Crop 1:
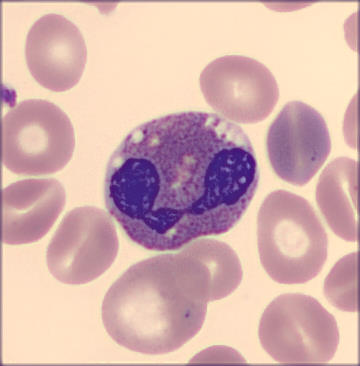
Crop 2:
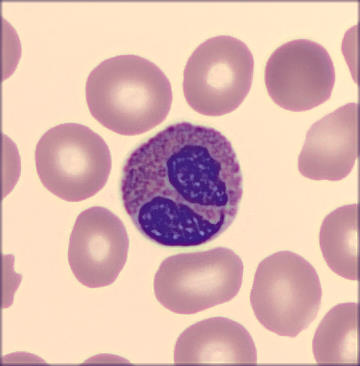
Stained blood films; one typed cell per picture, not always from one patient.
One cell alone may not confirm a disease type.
Crop 1: eosinophil
Crop 2: eosinophil